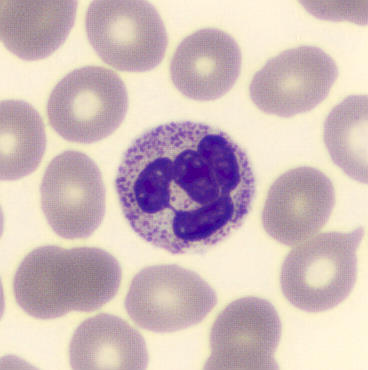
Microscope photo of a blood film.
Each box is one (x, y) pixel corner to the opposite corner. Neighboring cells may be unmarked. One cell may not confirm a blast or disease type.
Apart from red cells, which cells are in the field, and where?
Neutrophil: (113, 117) to (258, 259)